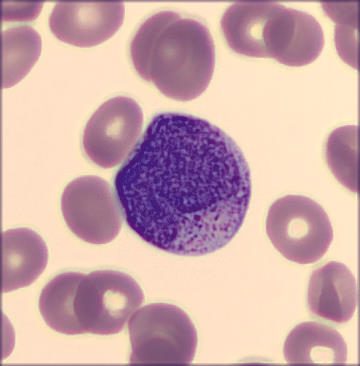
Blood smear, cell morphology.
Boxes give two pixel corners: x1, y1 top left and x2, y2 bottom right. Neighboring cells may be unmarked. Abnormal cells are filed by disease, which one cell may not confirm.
Myelocyte: x1=112 y1=110 x2=254 y2=258